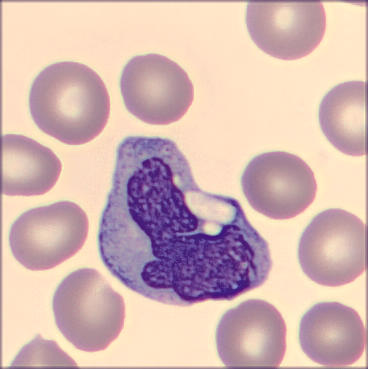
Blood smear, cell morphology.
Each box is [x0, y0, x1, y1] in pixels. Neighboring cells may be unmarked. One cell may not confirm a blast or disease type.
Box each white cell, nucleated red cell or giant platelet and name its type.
Monocyte: [95, 135, 269, 310]